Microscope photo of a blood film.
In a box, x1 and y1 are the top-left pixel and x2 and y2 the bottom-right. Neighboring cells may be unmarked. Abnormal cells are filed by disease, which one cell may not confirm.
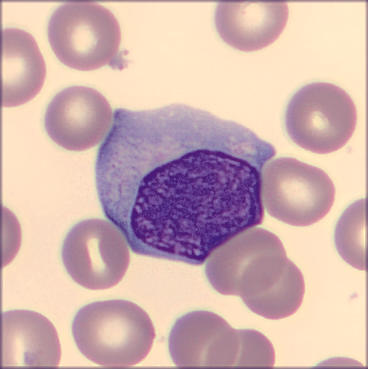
Hyperbasophilic/activated lymphocyte: x1=93 y1=103 x2=271 y2=268